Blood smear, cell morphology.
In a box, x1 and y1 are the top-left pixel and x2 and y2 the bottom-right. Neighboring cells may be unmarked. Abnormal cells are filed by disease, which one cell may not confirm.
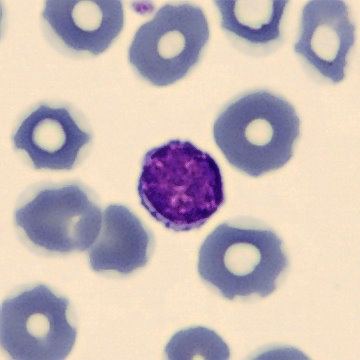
x1=135 y1=135 x2=226 y2=233: chronic lymphocytic leukemia cell